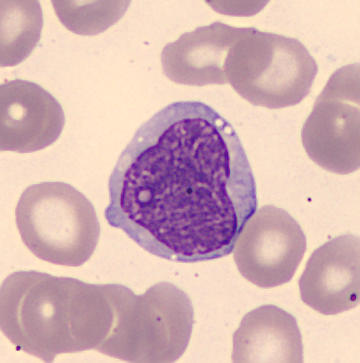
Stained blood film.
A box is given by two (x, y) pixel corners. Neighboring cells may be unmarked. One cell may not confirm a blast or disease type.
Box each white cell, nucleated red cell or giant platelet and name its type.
Mantle cell lymphoma cell: (105, 100)-(257, 265)